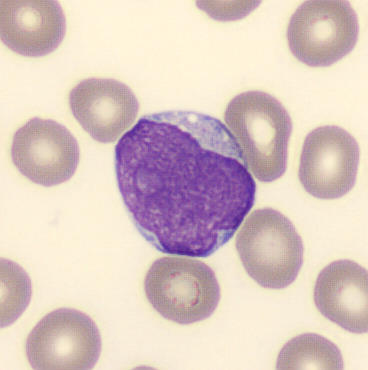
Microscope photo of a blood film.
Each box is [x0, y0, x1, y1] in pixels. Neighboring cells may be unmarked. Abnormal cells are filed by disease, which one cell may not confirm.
Myeloblast: [111, 104, 257, 259]